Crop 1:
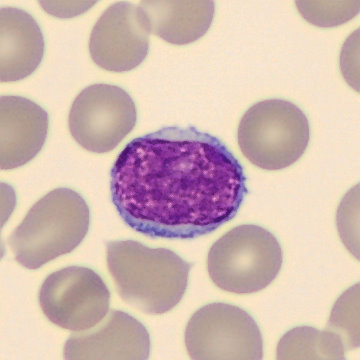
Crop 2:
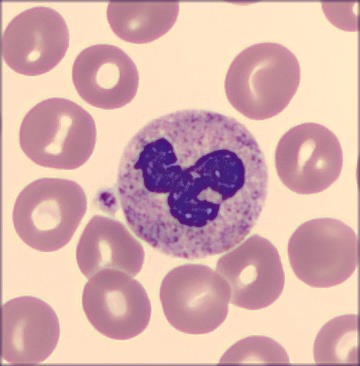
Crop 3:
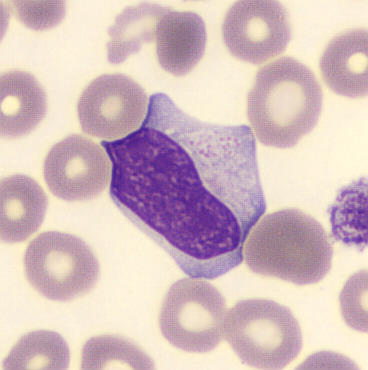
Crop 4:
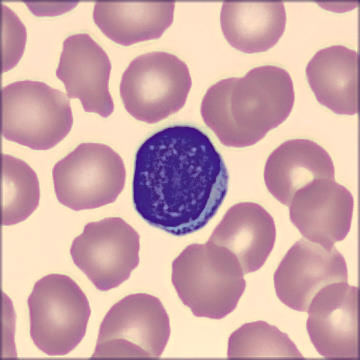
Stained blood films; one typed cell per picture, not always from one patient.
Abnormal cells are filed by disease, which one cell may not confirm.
Crop 1: chronic lymphocytic leukemia cell
Crop 2: neutrophil
Crop 3: hyperbasophilic/activated lymphocyte
Crop 4: chronic lymphocytic leukemia cell